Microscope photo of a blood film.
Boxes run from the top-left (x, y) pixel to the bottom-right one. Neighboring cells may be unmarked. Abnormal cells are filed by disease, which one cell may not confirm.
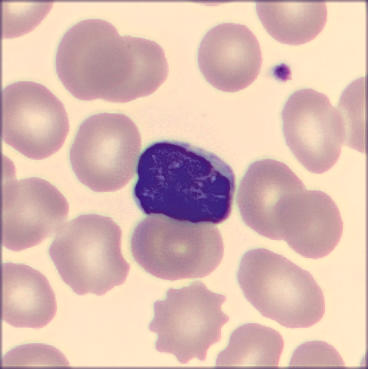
(131, 137) to (237, 223): chronic lymphocytic leukemia cell